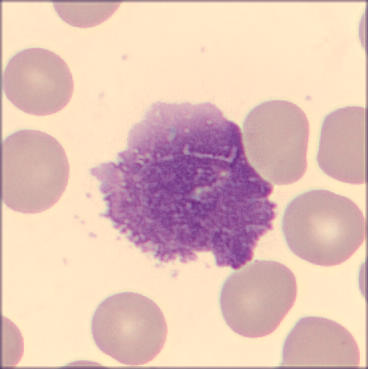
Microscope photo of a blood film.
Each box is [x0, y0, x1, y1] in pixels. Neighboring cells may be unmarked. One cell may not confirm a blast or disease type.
[96, 102, 276, 271]: lysed cell